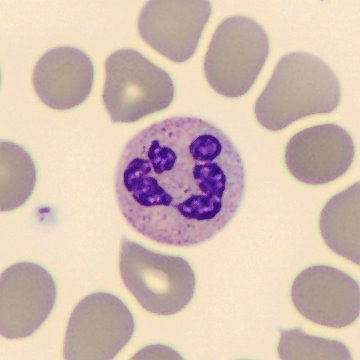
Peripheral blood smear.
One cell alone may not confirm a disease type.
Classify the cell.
Neutrophil.